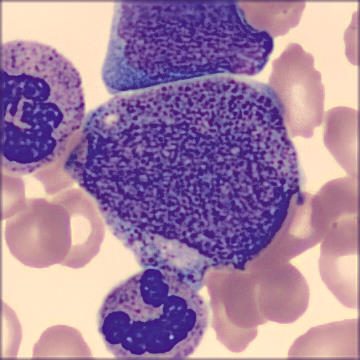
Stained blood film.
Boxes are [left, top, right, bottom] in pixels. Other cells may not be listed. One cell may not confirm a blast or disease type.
Promyelocyte: [63, 53, 296, 292]